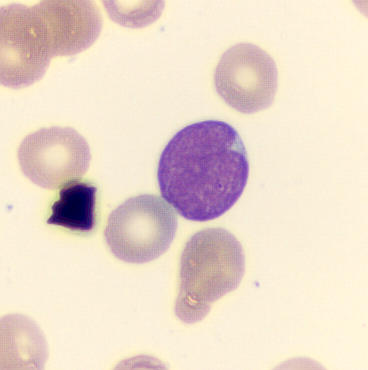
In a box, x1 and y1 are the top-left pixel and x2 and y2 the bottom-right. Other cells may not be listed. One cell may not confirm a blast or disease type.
Blood smear, cell morphology.
x1=154 y1=117 x2=252 y2=223: lymphoblast